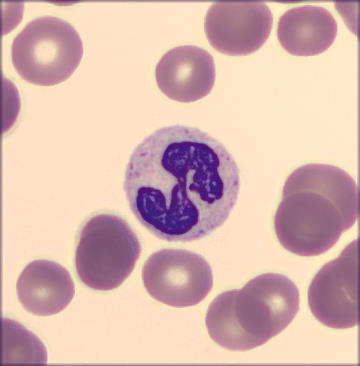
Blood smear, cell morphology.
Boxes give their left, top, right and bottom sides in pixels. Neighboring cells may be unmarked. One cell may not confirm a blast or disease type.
left=124, top=122, right=239, bottom=242: neutrophil